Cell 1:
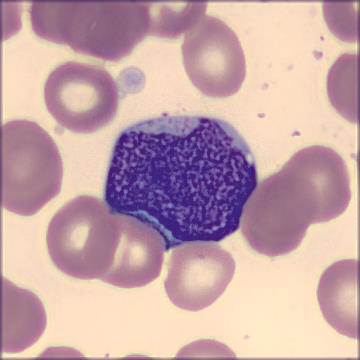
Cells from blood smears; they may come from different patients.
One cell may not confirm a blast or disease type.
Undifferentiated blast.
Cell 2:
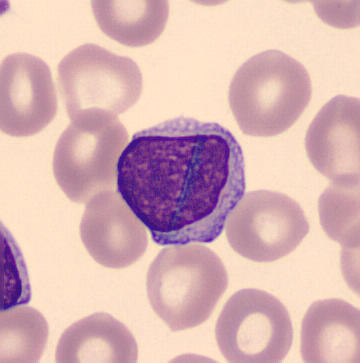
Chronic lymphocytic leukemia cell.